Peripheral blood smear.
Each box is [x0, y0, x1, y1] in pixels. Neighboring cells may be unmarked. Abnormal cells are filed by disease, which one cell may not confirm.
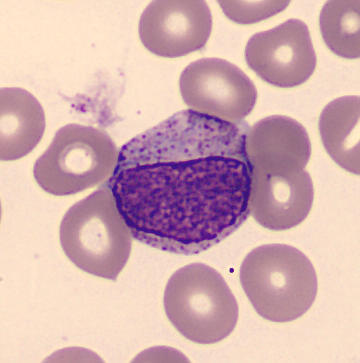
[108, 108, 257, 256]: myelocyte